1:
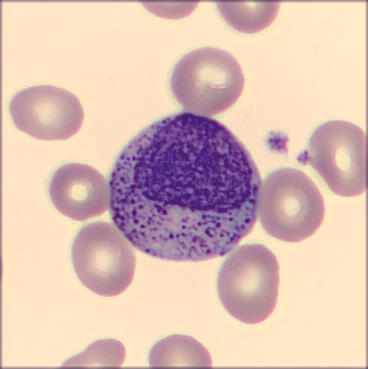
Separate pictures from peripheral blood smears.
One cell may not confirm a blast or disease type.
Myelocyte.
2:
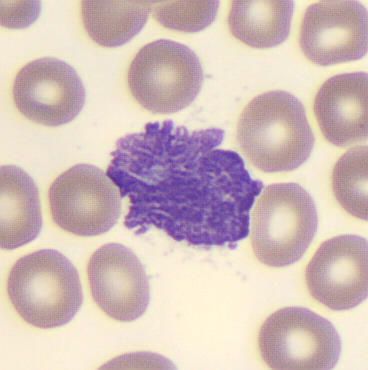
Lysed cell.